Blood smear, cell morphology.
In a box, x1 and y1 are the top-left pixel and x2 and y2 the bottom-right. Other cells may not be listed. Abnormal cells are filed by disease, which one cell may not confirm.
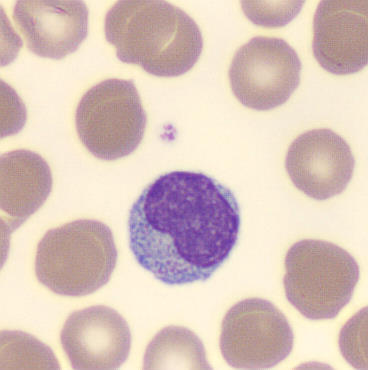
x1=123 y1=165 x2=244 y2=288: large granular lymphocyte